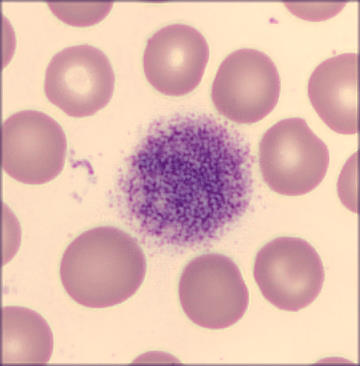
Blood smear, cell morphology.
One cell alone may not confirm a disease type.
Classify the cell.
The cell is a giant platelet.